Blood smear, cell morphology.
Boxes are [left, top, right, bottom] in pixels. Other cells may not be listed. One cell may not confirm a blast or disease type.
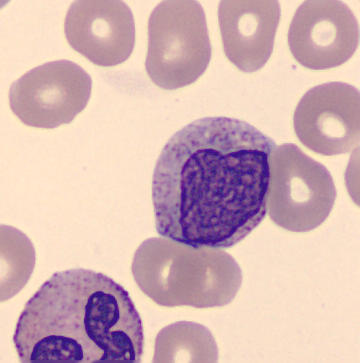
[149, 115, 275, 251]: myelocyte